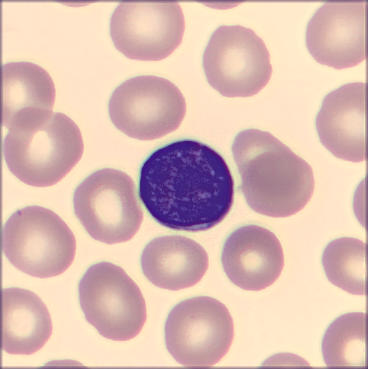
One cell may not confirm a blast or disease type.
Blood smear, cell morphology.
Chronic lymphocytic leukemia cell.